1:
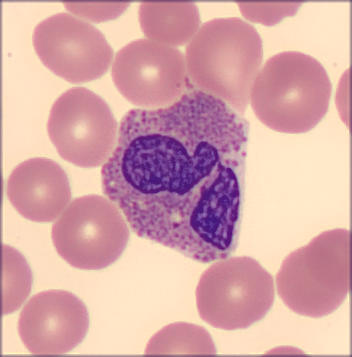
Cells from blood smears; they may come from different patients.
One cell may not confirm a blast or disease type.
Eosinophil.
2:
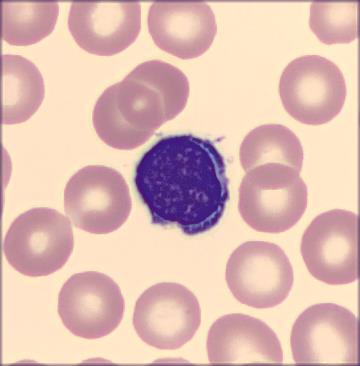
Lymphocyte.